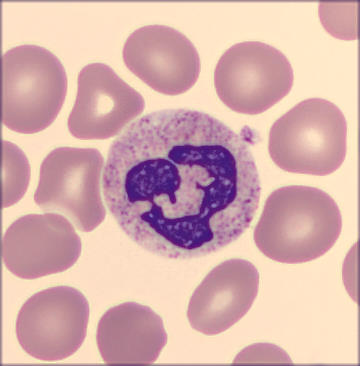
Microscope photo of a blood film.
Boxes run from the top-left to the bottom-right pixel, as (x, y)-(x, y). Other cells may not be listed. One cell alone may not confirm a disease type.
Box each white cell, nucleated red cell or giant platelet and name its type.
Neutrophil: (101, 107)-(261, 261)